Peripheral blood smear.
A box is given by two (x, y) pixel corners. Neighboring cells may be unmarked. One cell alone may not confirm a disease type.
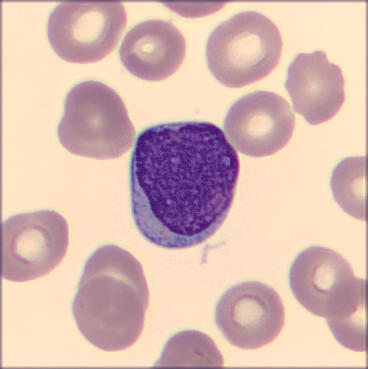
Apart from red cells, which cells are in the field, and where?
Undifferentiated blast: (127, 117)-(241, 251)